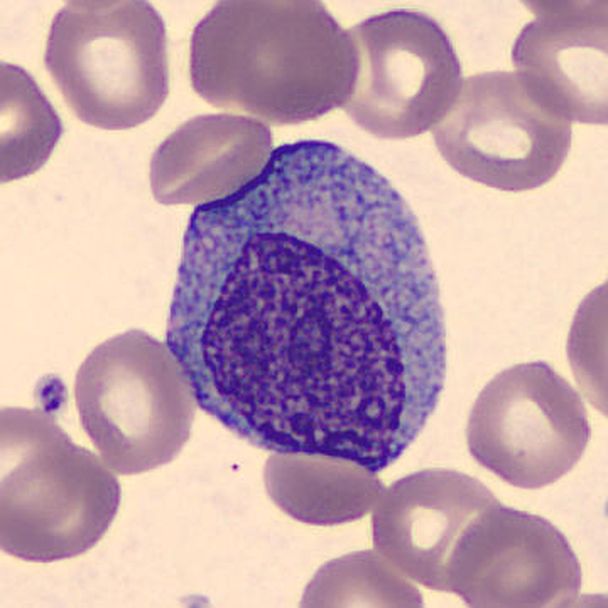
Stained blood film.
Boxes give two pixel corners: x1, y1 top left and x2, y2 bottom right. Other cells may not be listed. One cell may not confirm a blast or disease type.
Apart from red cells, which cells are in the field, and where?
Promyelocyte: x1=154 y1=97 x2=450 y2=473